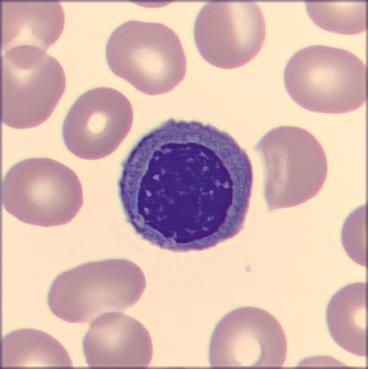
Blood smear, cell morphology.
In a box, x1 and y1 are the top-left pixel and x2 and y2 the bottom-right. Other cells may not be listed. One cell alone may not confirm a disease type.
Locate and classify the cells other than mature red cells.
Erythroblast: x1=116 y1=117 x2=254 y2=255